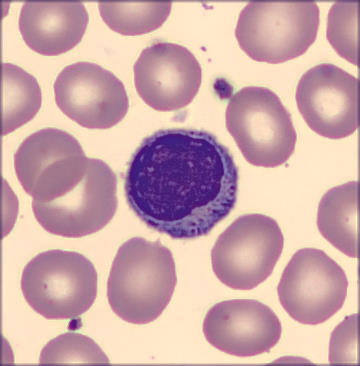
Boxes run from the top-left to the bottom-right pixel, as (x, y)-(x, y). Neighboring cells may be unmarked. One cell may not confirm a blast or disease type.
Stained blood film.
Large granular lymphocyte: (124, 126)-(239, 239)